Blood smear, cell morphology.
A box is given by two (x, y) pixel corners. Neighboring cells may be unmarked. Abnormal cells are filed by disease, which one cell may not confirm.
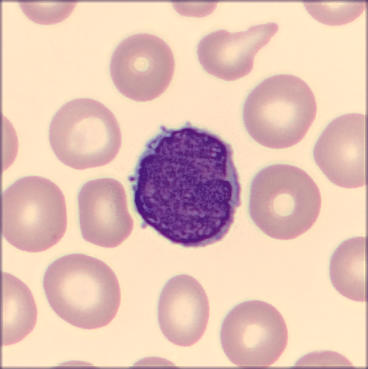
(129, 122)-(242, 249): Sézary cell